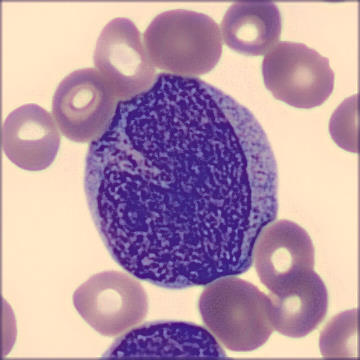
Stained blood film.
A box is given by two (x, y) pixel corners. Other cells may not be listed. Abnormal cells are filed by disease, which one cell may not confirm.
Acute promyelocytic leukemia (AML-M3) cell: (82, 65)-(281, 292)